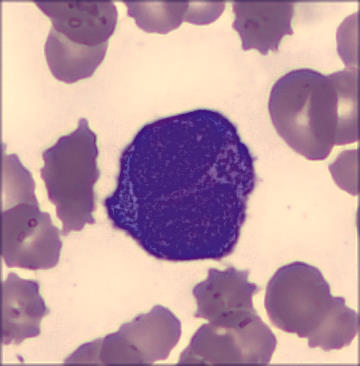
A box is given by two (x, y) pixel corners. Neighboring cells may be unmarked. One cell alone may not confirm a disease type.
Blood smear, cell morphology.
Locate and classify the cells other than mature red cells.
Acute promyelocytic leukemia (AML-M3) cell: (103, 107)-(258, 264)